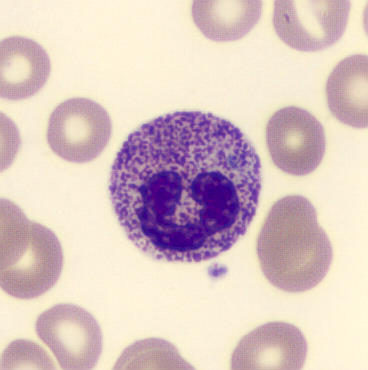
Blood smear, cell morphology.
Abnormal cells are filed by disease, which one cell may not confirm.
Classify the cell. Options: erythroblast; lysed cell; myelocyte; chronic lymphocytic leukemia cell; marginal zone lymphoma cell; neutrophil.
The cell is a neutrophil.